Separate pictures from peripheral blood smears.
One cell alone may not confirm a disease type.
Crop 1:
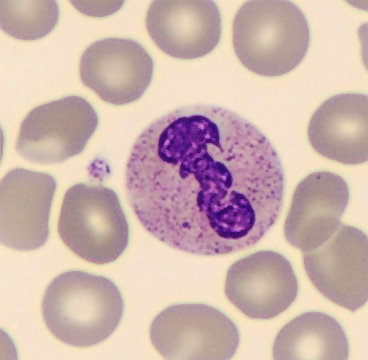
Neutrophil.
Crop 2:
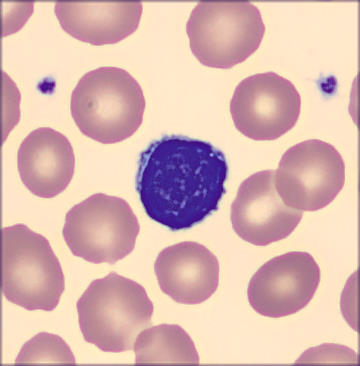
Follicular lymphoma cell.
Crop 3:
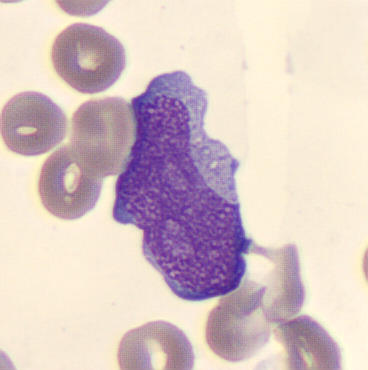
Myeloblast.
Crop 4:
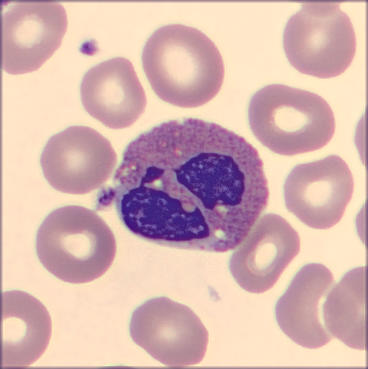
Eosinophil.